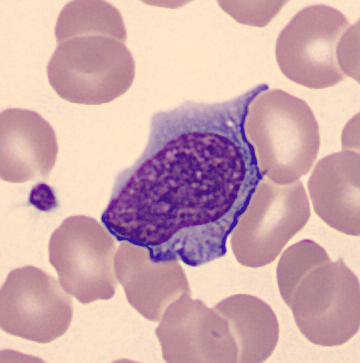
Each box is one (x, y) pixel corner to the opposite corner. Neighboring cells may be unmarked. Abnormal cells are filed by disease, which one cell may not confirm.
Stained blood film.
Hyperbasophilic/activated lymphocyte: (101, 101) to (260, 267)